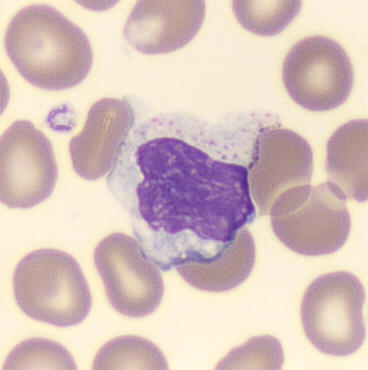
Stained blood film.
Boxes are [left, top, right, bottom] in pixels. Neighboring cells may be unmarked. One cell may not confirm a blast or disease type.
[105, 109, 257, 281]: large granular lymphocyte